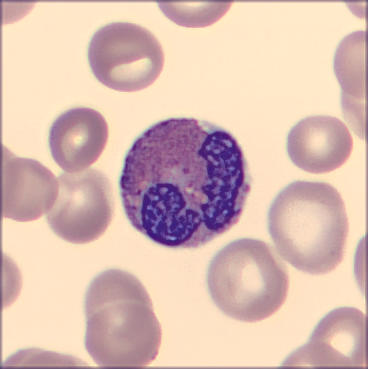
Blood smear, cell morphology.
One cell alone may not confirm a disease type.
Classified as an eosinophil.